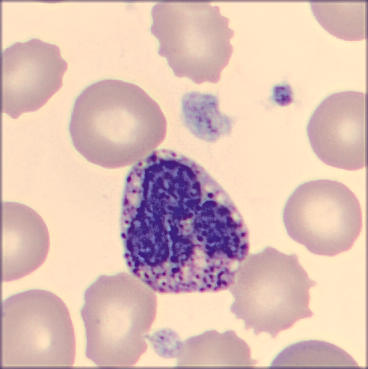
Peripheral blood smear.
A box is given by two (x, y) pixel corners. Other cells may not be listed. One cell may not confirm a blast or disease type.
(115, 147)-(249, 296): basophil